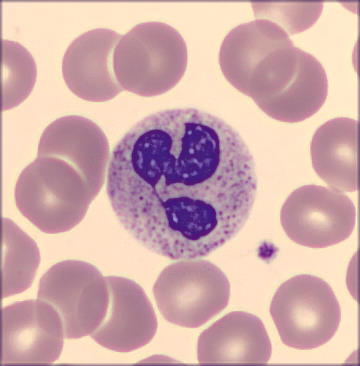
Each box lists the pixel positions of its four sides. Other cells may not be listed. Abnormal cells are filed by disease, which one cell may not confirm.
Microscope photo of a blood film.
left=106, top=104, right=257, bottom=260: neutrophil